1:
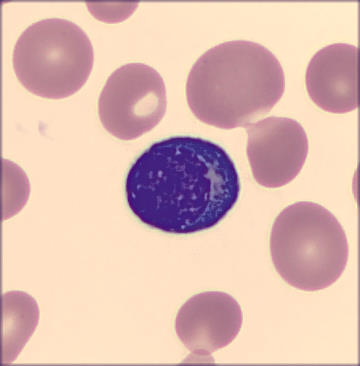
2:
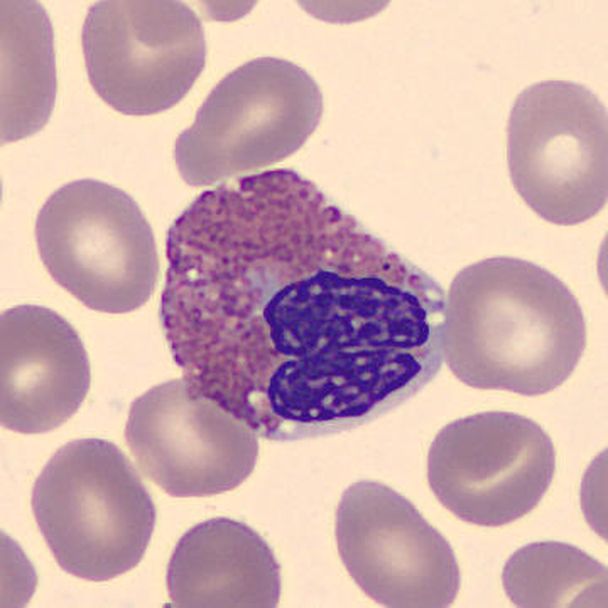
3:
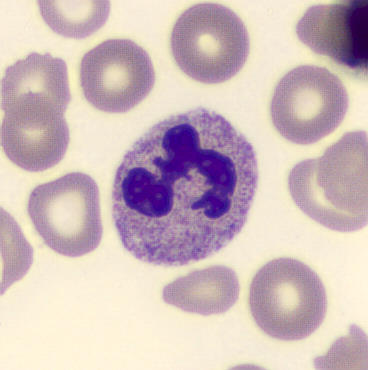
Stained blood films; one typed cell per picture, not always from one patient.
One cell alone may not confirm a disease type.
1: erythroblast
2: eosinophil
3: neutrophil